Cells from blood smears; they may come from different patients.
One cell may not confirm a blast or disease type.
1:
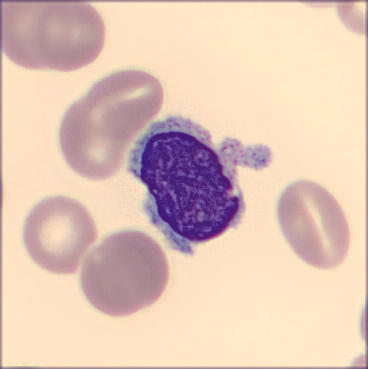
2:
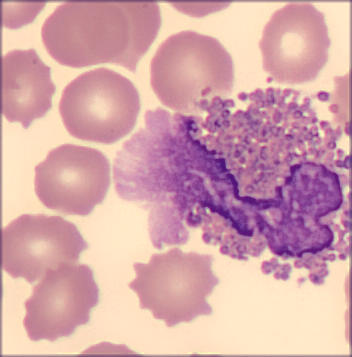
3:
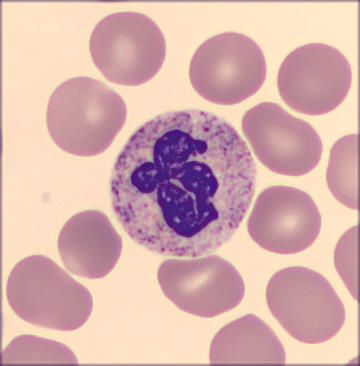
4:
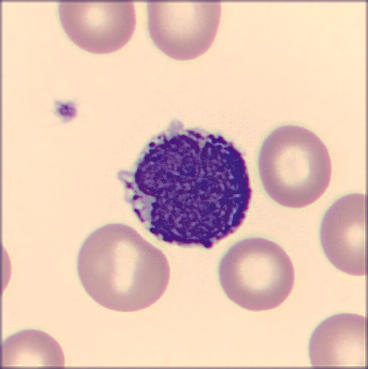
1: large granular lymphocyte
2: eosinophil
3: neutrophil
4: basophil